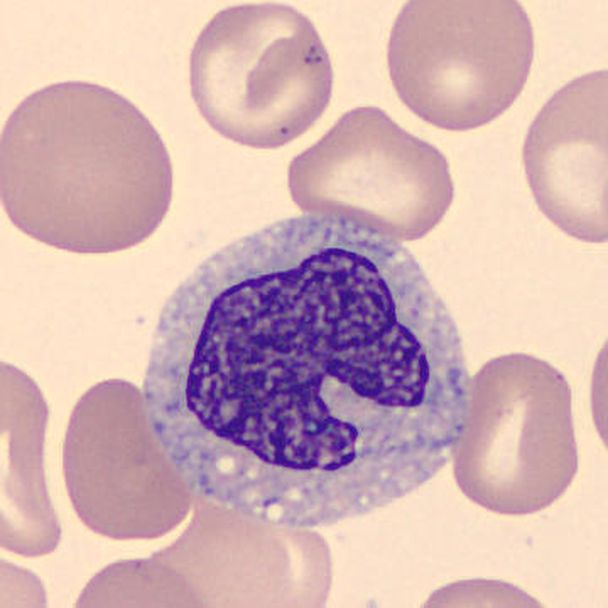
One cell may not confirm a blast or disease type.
Stained blood film.
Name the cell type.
The cell is a monocyte.